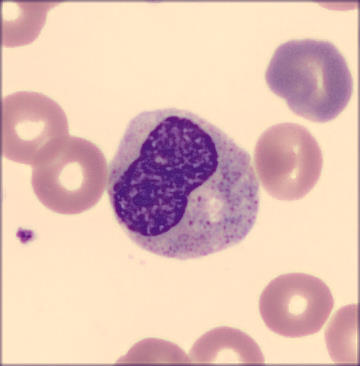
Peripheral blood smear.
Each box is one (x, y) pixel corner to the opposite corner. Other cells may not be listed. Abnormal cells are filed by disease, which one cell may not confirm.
Metamyelocyte: (106, 106) to (260, 261)